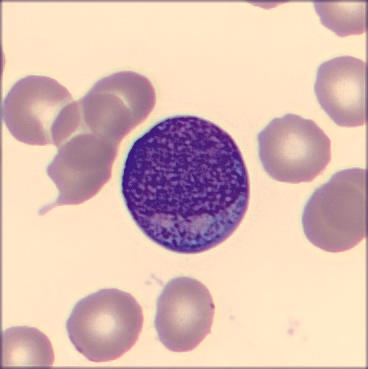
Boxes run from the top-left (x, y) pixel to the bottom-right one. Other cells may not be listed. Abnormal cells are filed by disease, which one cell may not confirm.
Microscope photo of a blood film.
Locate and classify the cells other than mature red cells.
Myeloblast: (118, 113) to (254, 257)